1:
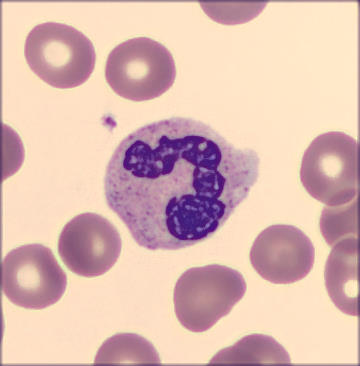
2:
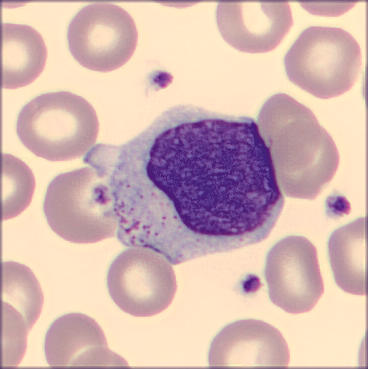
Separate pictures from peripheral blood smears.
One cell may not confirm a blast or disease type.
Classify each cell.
1: neutrophil
2: large granular lymphocyte